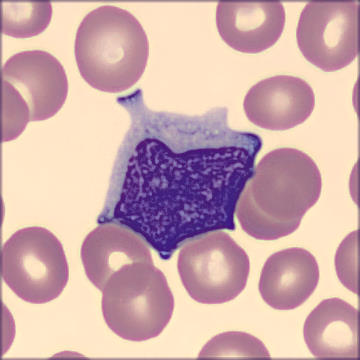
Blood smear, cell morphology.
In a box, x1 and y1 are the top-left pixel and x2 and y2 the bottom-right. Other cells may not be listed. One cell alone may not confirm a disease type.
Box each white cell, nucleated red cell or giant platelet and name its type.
Chronic lymphocytic leukemia cell: x1=98 y1=108 x2=262 y2=256